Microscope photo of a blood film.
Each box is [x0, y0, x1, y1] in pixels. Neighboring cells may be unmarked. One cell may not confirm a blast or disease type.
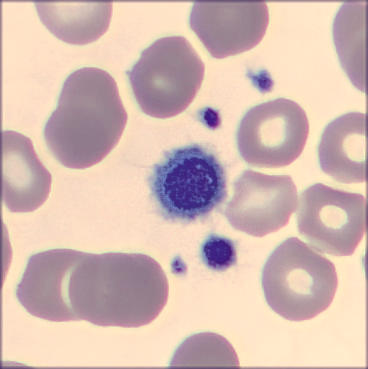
[146, 143, 228, 223]: giant platelet